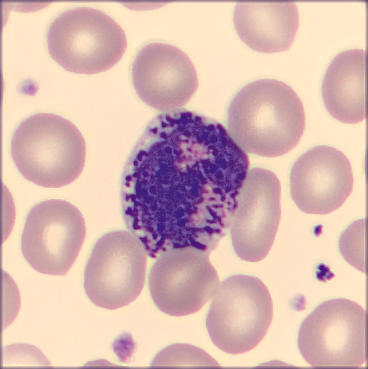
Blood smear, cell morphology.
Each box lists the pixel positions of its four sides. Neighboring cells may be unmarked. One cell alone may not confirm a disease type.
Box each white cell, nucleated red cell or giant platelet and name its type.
Basophil: left=117, top=105, right=250, bottom=260